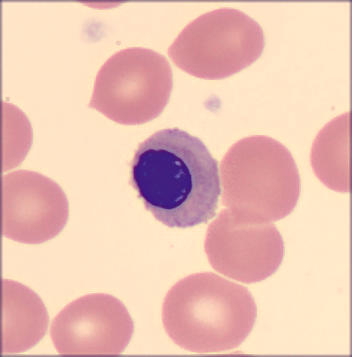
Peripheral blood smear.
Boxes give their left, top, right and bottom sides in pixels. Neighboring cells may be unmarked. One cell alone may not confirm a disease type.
left=129, top=128, right=220, bottom=229: erythroblast